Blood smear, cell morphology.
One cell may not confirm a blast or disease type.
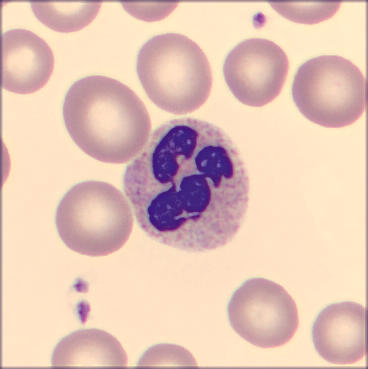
Neutrophil.